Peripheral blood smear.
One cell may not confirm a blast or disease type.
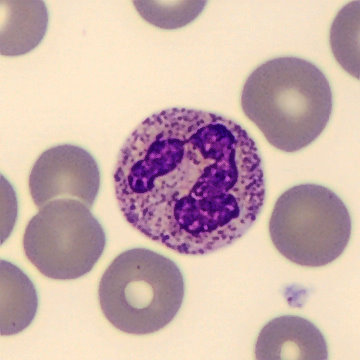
The cell is a neutrophil.